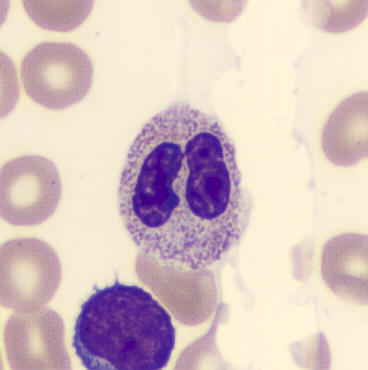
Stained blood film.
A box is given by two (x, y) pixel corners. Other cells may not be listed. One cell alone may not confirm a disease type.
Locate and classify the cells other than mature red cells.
Lymphocyte: (69, 281)-(178, 369)
Neutrophil: (115, 99)-(251, 266)